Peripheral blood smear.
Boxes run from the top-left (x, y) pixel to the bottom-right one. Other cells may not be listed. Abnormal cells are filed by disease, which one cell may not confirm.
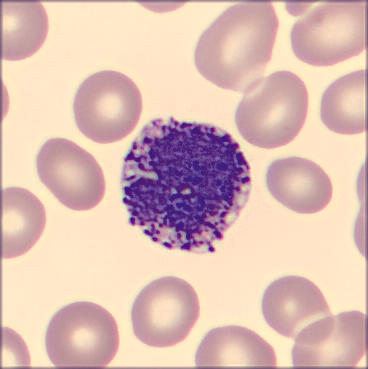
(118, 114) to (254, 256): basophil